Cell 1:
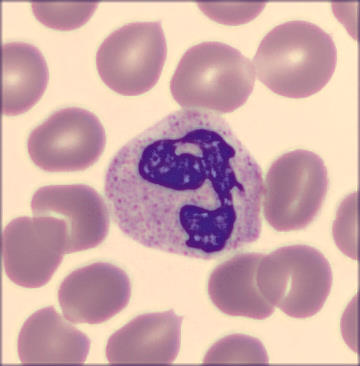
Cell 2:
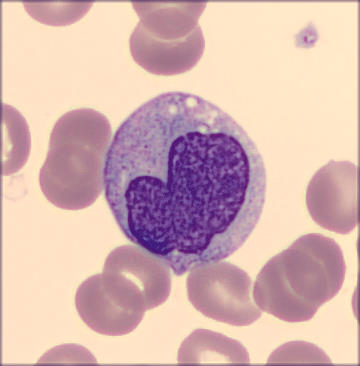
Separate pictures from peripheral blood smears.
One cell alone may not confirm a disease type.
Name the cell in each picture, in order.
Cell 1: neutrophil
Cell 2: monocyte